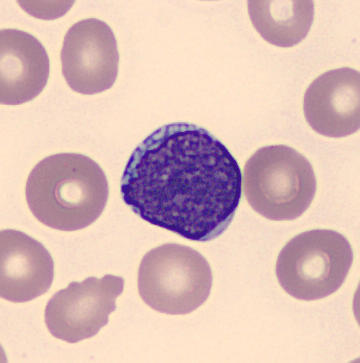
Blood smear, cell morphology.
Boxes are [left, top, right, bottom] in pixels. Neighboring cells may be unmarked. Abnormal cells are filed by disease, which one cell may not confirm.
[119, 119, 243, 242]: lymphoblast